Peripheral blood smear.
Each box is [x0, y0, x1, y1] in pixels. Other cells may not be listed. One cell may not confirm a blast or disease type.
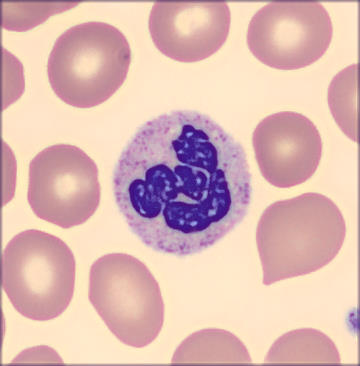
[111, 106, 252, 257]: neutrophil